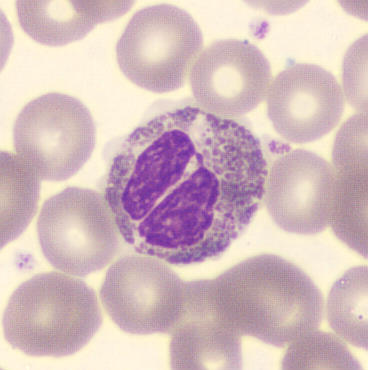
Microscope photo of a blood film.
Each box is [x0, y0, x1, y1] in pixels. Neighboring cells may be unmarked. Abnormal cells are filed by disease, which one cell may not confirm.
Eosinophil: [103, 98, 268, 267]